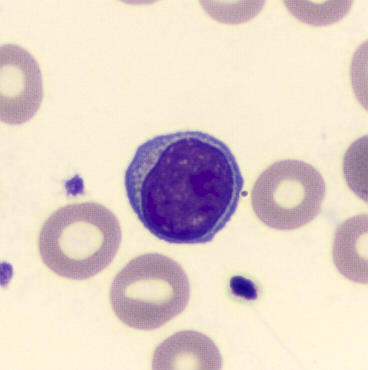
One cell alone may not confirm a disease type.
Stained blood film.
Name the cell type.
Lymphocyte.